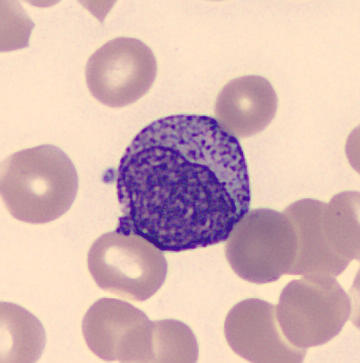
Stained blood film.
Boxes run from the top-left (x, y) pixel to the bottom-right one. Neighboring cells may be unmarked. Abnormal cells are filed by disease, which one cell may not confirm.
(114, 112) to (253, 255): myelocyte